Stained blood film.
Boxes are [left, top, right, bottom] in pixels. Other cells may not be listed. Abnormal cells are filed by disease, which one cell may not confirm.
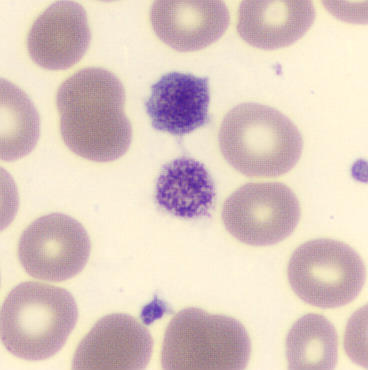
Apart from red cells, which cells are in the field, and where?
Giant platelet: [143, 68, 212, 136]
Giant platelet: [152, 157, 216, 220]